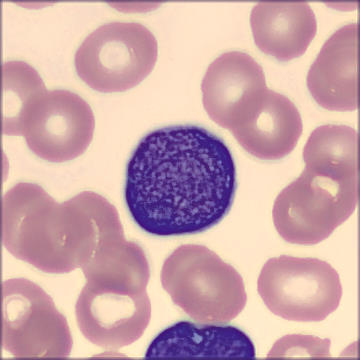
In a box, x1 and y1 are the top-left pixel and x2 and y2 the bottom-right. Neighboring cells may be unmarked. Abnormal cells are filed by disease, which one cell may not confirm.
Stained blood film.
Undifferentiated blast: x1=123 y1=122 x2=238 y2=237